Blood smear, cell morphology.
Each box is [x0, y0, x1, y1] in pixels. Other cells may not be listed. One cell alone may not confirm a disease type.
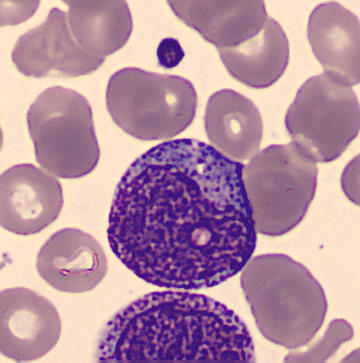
Promyelocyte: [105, 136, 258, 291]